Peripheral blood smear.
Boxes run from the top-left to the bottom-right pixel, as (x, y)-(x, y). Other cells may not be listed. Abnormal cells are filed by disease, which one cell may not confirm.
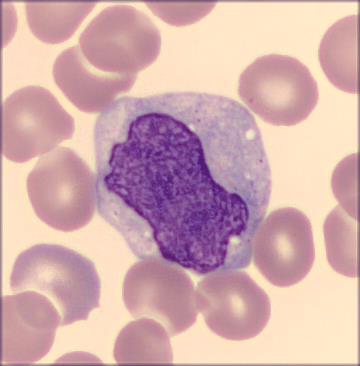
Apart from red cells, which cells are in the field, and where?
Monocyte: (92, 88)-(272, 276)